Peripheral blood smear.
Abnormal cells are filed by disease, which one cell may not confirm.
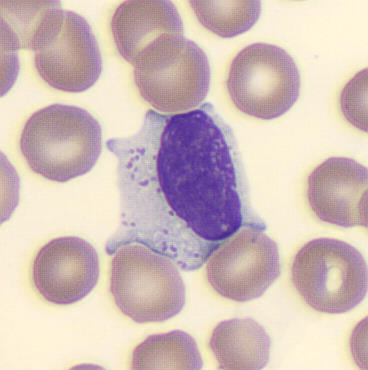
Classified as a large granular lymphocyte.